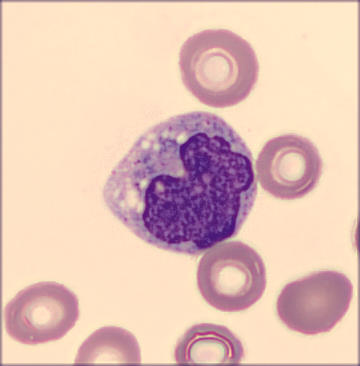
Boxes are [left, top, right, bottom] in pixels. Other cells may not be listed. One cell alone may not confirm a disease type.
Blood smear, cell morphology.
Monocyte: [101, 109, 255, 258]